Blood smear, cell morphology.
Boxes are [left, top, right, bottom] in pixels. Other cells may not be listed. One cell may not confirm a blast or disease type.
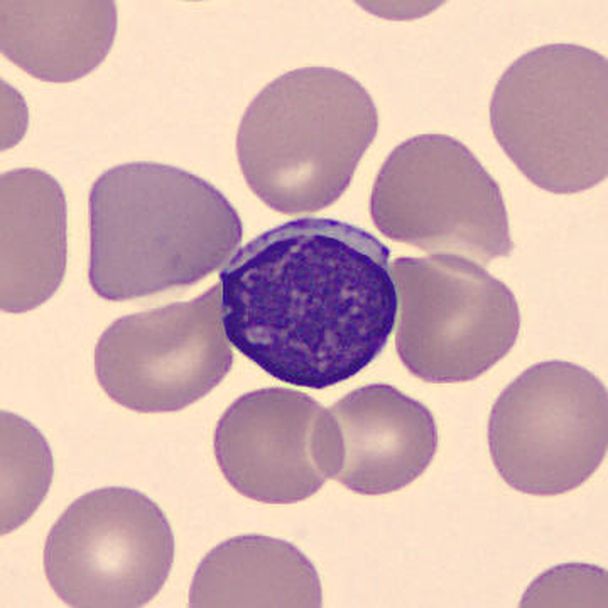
Chronic lymphocytic leukemia cell: [220, 214, 398, 390]